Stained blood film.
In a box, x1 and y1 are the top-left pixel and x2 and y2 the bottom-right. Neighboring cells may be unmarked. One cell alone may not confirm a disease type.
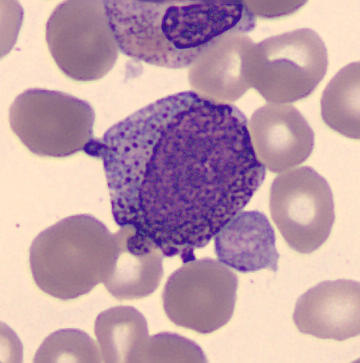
Promyelocyte: x1=101 y1=90 x2=262 y2=255